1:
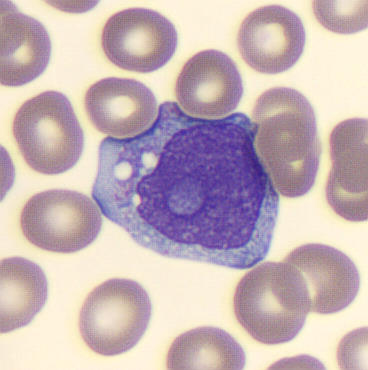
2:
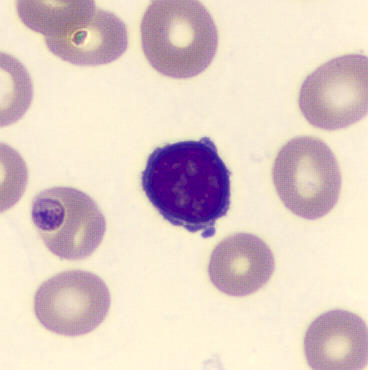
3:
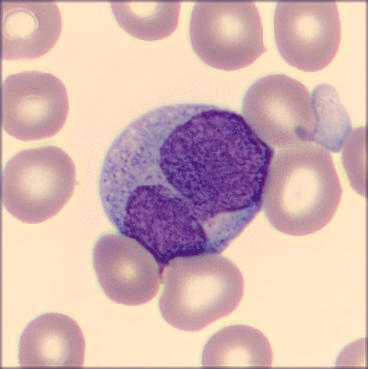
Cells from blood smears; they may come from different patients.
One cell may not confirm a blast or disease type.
1: myeloblast
2: lymphocyte
3: monoblast